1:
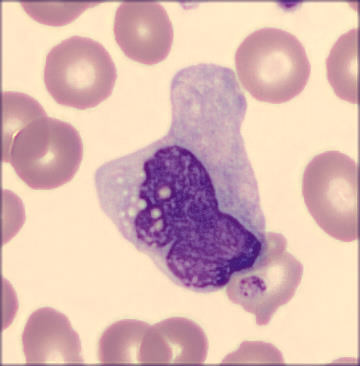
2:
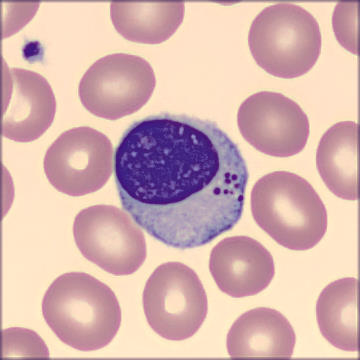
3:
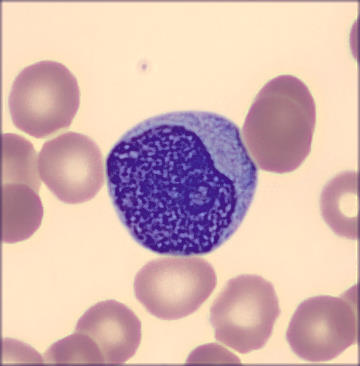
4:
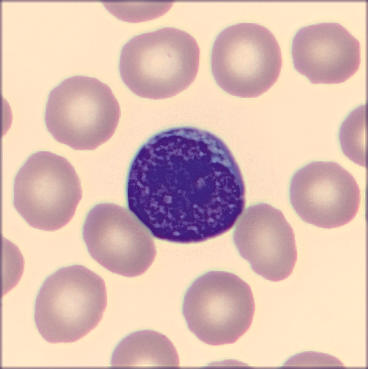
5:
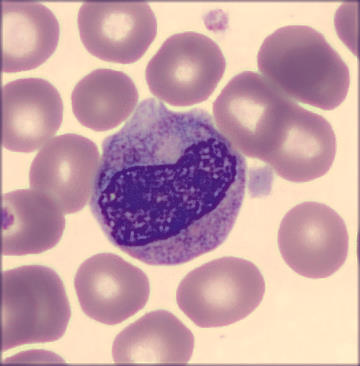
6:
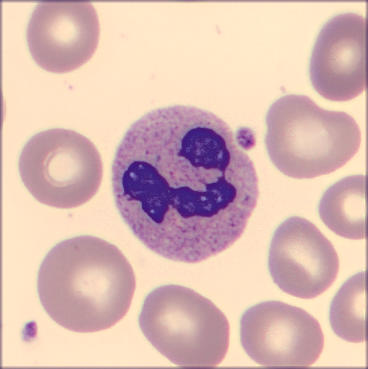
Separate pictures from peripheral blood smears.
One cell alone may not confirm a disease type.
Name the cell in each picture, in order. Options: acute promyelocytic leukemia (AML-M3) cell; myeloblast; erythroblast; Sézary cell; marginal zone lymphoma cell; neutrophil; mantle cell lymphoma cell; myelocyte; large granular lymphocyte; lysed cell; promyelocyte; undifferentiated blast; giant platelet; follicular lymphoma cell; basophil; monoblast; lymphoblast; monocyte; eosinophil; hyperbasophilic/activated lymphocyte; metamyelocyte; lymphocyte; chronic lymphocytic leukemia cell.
1: monocyte
2: large granular lymphocyte
3: undifferentiated blast
4: lymphoblast
5: metamyelocyte
6: neutrophil